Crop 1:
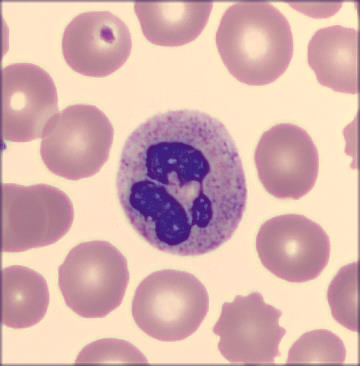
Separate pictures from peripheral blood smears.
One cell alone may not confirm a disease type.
Neutrophil.
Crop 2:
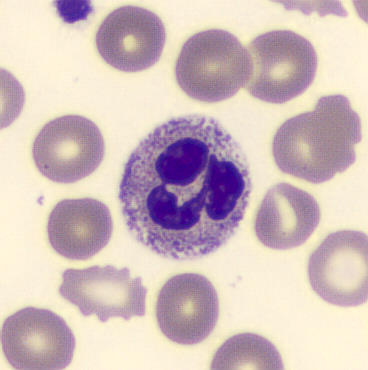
Neutrophil.
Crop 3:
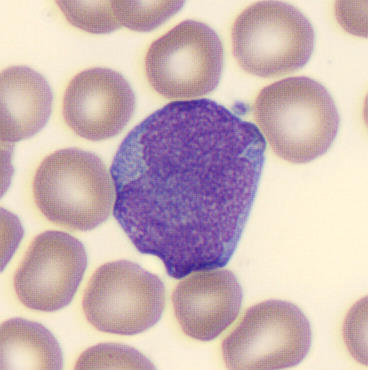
Myeloblast.
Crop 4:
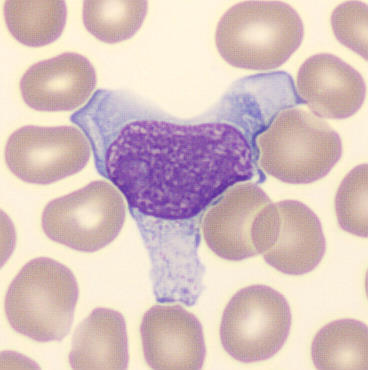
Hyperbasophilic/activated lymphocyte.
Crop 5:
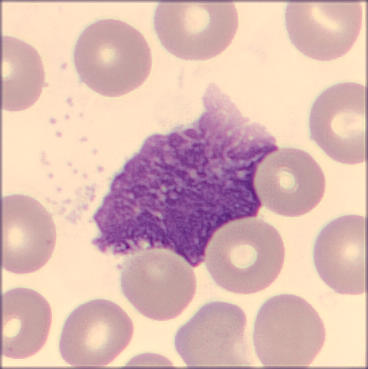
Lysed cell.
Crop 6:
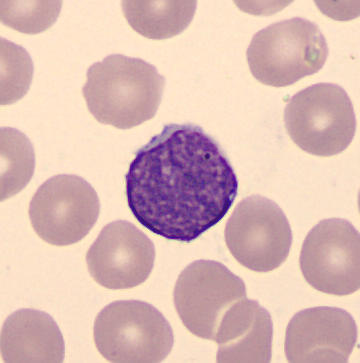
Mantle cell lymphoma cell.